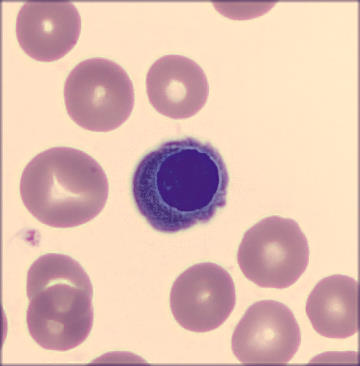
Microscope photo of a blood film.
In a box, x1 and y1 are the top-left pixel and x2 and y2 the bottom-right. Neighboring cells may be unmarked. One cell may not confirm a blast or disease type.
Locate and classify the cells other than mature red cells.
Erythroblast: x1=130 y1=134 x2=229 y2=233